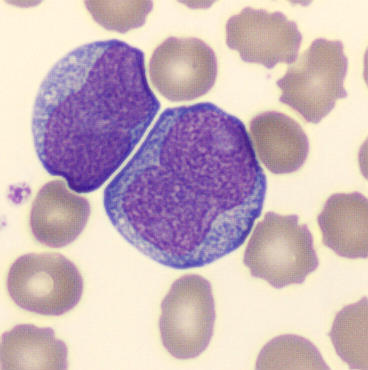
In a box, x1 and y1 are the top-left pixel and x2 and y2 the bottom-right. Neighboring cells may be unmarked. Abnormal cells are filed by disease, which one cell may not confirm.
Blood smear, cell morphology.
Monoblast: x1=38 y1=41 x2=142 y2=203
Monoblast: x1=101 y1=102 x2=269 y2=271